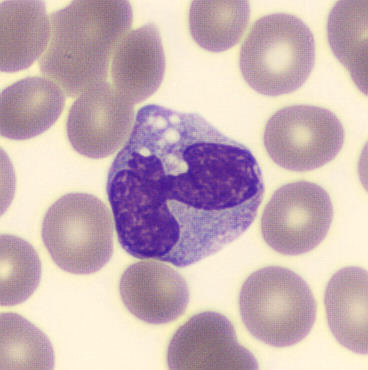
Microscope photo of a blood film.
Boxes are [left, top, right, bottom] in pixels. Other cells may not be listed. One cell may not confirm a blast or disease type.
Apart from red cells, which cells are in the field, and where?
Monocyte: [103, 104, 267, 269]